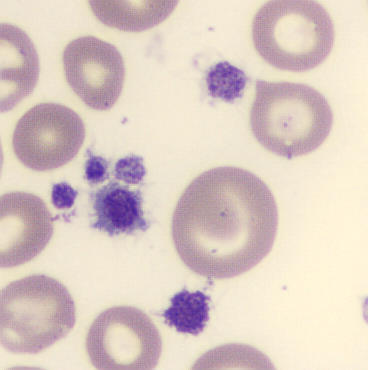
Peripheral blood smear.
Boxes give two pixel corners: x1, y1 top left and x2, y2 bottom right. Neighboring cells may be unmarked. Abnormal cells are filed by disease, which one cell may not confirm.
Giant platelet: x1=87 y1=180 x2=160 y2=223
Giant platelet: x1=151 y1=261 x2=212 y2=345